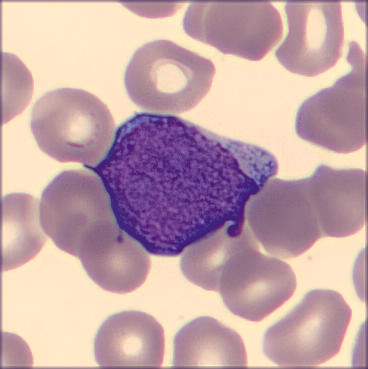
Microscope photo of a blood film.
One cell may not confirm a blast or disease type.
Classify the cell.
Myeloblast.